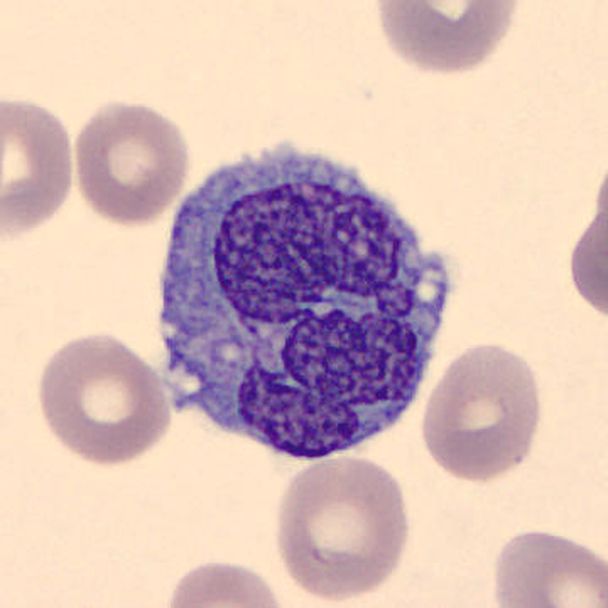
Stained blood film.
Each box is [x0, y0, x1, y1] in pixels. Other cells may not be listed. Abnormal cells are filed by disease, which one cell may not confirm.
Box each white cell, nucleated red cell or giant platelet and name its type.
Monocyte: [155, 139, 451, 463]